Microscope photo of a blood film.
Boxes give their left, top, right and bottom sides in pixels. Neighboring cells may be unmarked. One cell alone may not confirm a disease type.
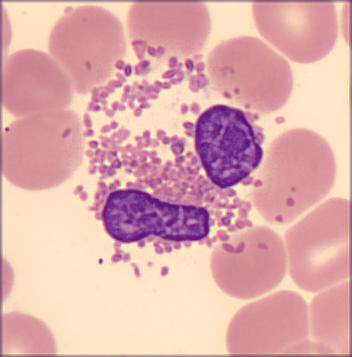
left=84, top=52, right=256, bottom=251: eosinophil
left=193, top=103, right=265, bottom=188: lysed cell